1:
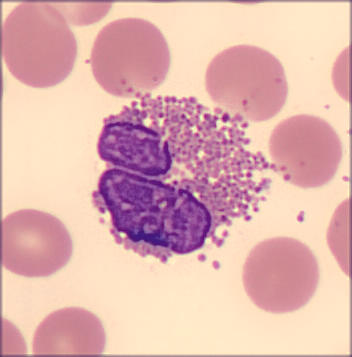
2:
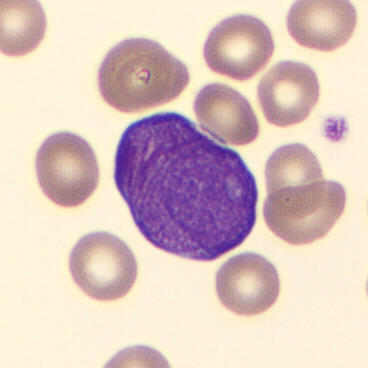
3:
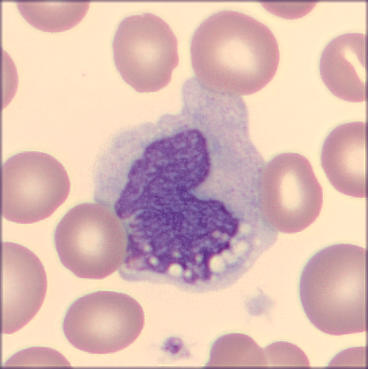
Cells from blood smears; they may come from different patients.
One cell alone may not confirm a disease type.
1: eosinophil
2: acute promyelocytic leukemia (AML-M3) cell
3: monocyte